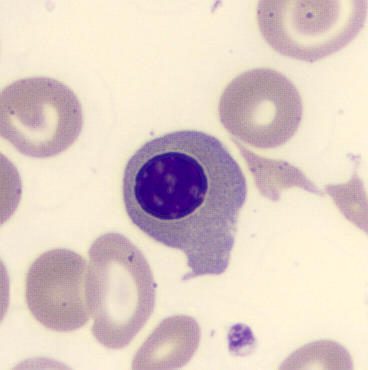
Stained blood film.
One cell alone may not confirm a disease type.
Erythroblast.